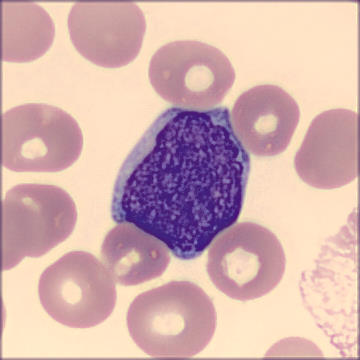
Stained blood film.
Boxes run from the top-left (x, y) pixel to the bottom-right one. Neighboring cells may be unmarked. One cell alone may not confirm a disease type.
(112, 103) to (252, 259): undifferentiated blast